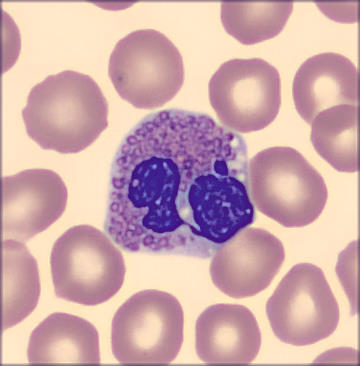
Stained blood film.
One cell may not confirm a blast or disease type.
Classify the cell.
The cell is an eosinophil.